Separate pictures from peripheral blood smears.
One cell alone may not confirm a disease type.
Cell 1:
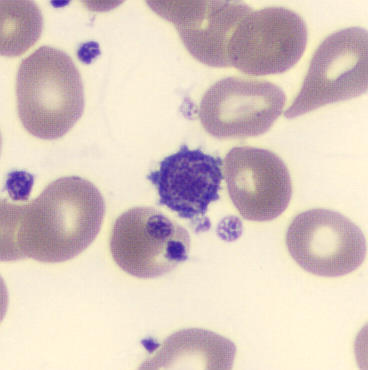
Giant platelet.
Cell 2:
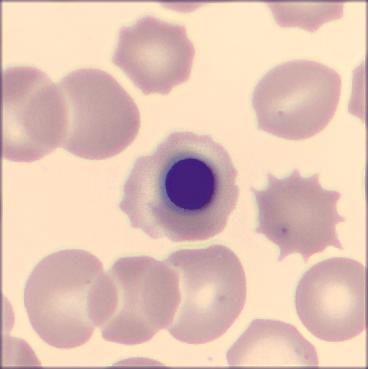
Erythroblast.
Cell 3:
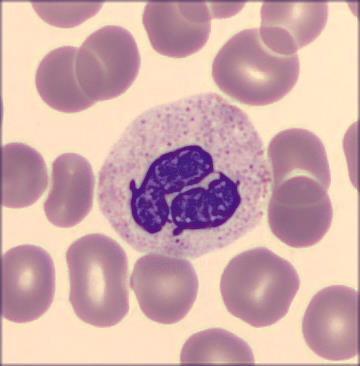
Neutrophil.
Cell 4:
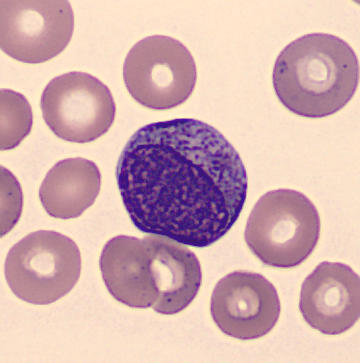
Myelocyte.